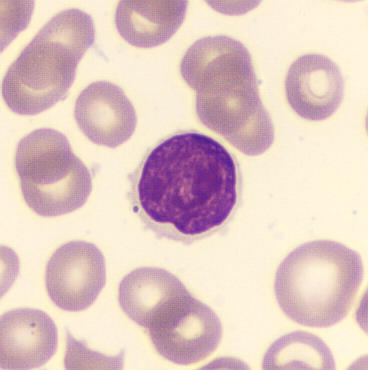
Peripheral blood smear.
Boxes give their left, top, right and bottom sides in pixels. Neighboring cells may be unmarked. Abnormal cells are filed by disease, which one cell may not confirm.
left=128, top=128, right=243, bottom=247: lymphoblast